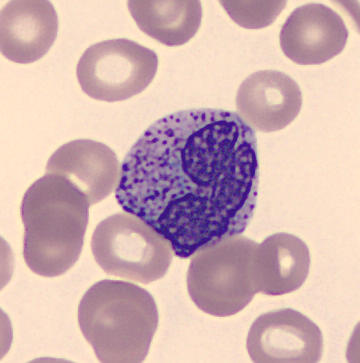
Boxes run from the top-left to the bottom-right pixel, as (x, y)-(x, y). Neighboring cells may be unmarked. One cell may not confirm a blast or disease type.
Blood smear, cell morphology.
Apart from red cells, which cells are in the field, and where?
Metamyelocyte: (115, 104)-(261, 258)